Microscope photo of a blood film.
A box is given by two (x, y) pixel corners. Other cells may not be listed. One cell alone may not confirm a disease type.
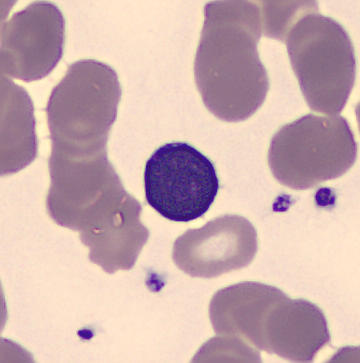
(142, 137)-(219, 222): Sézary cell